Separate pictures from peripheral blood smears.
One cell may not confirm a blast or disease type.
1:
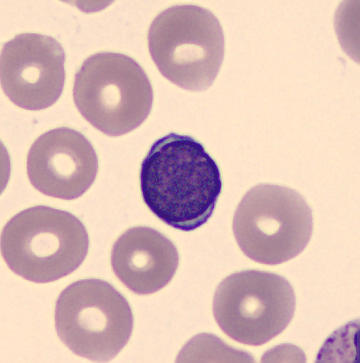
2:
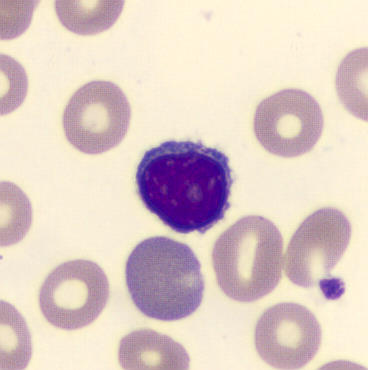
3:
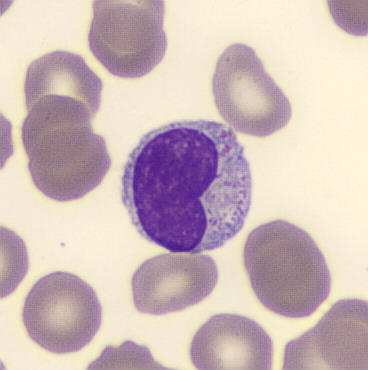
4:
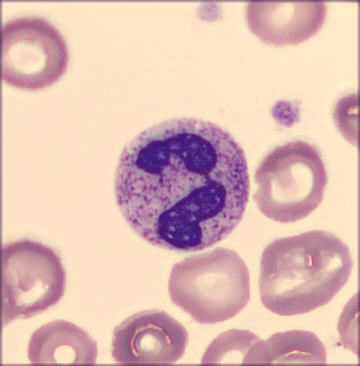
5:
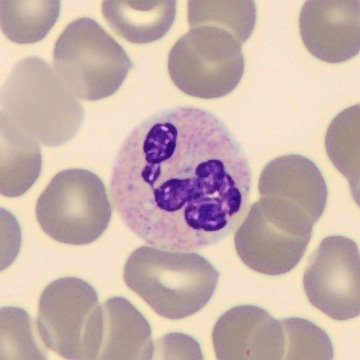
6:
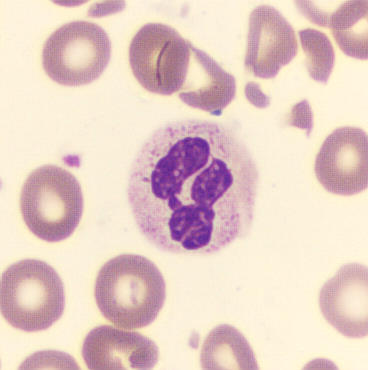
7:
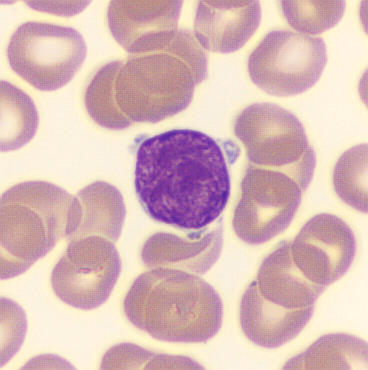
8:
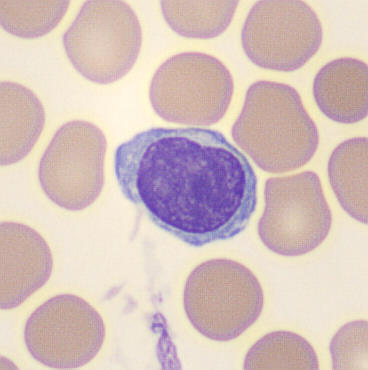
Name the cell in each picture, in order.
1: chronic lymphocytic leukemia cell
2: lymphocyte
3: large granular lymphocyte
4: neutrophil
5: neutrophil
6: neutrophil
7: Sézary cell
8: chronic lymphocytic leukemia cell